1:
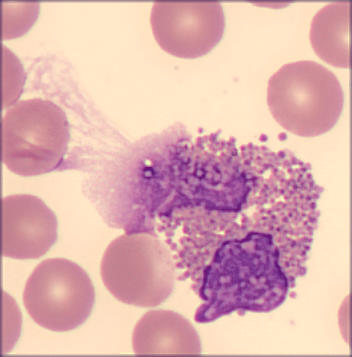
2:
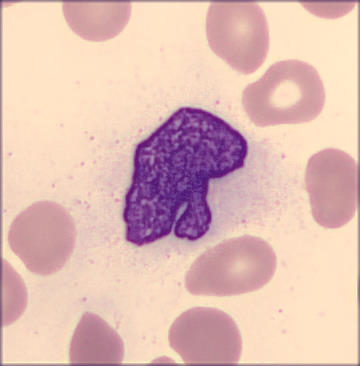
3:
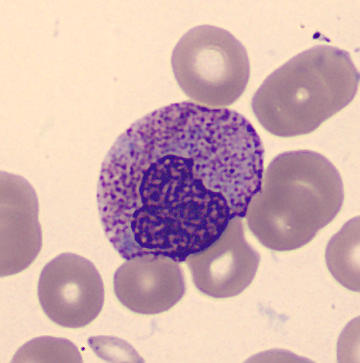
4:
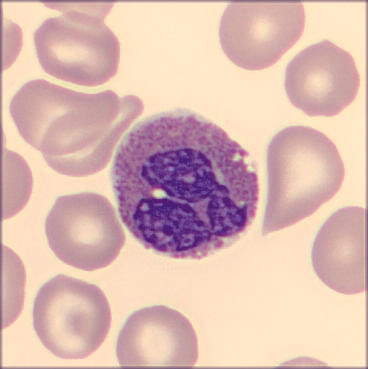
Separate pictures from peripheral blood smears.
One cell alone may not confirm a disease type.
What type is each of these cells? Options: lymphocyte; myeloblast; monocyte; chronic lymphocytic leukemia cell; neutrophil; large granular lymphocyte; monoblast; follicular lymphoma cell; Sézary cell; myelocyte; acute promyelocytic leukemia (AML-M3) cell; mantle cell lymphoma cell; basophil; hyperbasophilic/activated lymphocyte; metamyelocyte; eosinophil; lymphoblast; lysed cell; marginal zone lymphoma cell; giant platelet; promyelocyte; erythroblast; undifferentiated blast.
1: eosinophil
2: lysed cell
3: metamyelocyte
4: eosinophil